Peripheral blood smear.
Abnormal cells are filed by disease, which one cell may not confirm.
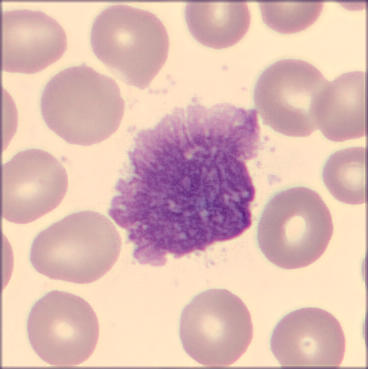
Cell type: lysed cell.